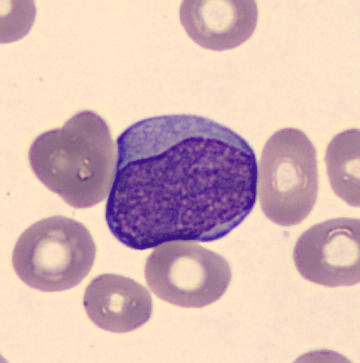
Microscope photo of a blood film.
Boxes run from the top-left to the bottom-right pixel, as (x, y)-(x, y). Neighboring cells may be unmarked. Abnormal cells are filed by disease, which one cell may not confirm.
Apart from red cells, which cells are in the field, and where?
Myeloblast: (103, 113)-(260, 253)